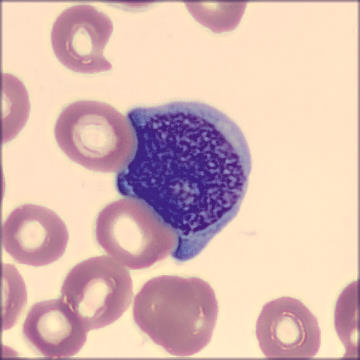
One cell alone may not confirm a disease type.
Blood smear, cell morphology.
Undifferentiated blast.